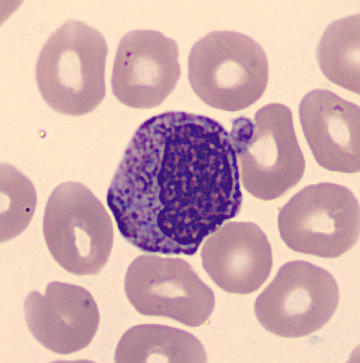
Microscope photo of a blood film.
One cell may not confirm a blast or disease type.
The cell is a myelocyte.